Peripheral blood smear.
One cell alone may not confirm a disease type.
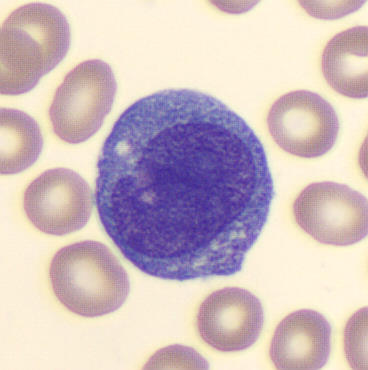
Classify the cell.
The cell is a monoblast.